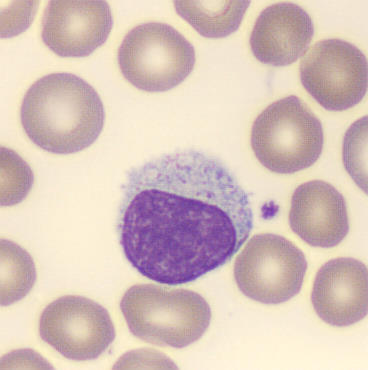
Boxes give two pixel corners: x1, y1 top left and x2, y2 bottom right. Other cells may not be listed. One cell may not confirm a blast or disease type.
Microscope photo of a blood film.
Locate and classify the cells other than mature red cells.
Large granular lymphocyte: x1=114 y1=144 x2=254 y2=288